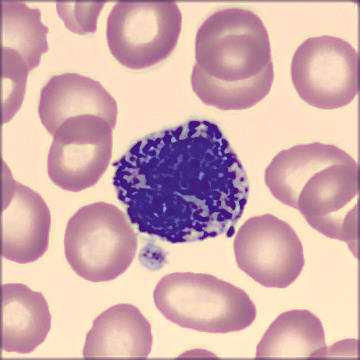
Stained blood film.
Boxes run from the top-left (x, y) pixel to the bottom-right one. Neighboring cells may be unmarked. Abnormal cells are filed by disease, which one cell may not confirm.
Basophil: (112, 116) to (251, 245)